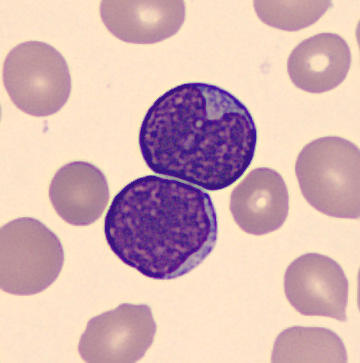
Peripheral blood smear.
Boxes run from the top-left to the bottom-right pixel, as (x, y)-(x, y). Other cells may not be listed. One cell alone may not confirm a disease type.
(81, 173)-(209, 268): lymphoblast
(122, 39)-(259, 187): lymphoblast